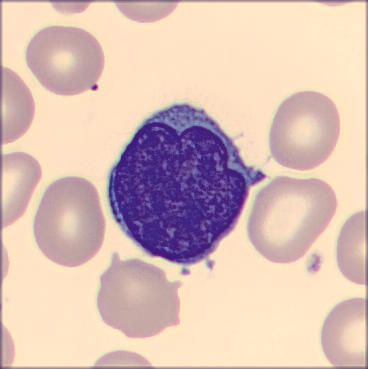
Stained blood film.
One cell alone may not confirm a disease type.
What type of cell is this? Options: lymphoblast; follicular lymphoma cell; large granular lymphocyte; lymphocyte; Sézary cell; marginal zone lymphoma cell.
Sézary cell.